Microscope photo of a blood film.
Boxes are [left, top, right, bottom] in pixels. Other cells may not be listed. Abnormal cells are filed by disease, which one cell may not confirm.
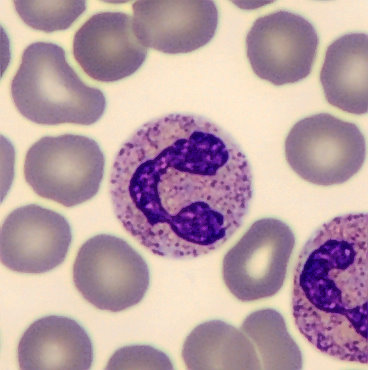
Neutrophil: [106, 109, 255, 261]